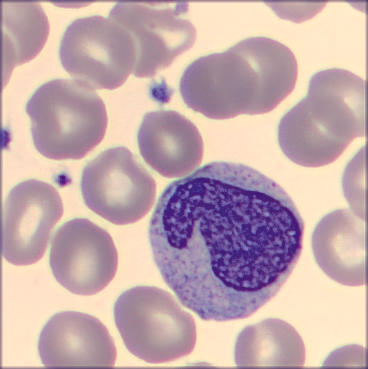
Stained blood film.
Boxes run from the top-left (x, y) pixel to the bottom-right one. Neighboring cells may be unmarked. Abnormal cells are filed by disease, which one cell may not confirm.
Monocyte: (146, 159) to (304, 323)